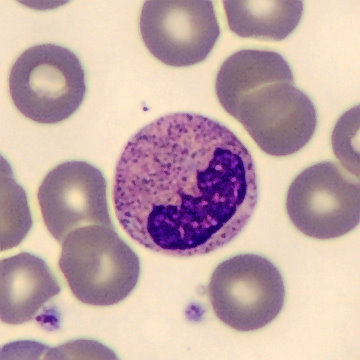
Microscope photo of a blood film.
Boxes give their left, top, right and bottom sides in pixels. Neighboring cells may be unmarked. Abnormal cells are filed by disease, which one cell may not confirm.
left=109, top=111, right=262, bottom=259: neutrophil